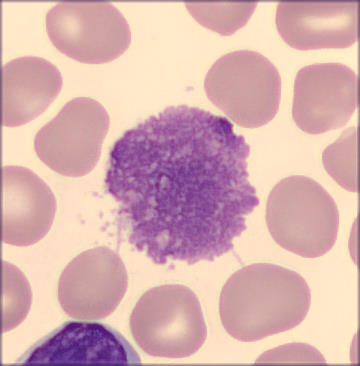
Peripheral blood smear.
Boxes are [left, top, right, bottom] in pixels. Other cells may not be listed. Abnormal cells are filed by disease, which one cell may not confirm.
[102, 105, 256, 265]: lysed cell